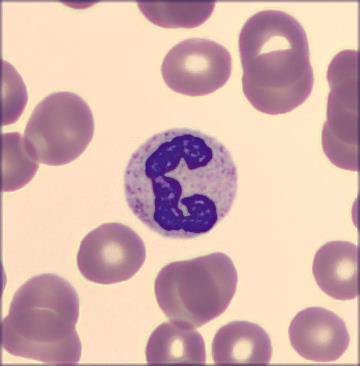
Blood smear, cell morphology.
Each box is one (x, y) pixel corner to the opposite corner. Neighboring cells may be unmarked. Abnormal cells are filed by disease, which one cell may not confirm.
(124, 125) to (238, 239): neutrophil